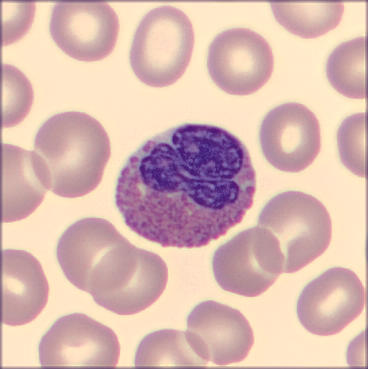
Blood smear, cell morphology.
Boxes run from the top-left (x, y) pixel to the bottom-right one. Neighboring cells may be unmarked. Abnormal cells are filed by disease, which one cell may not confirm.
Eosinophil: (114, 120) to (257, 250)